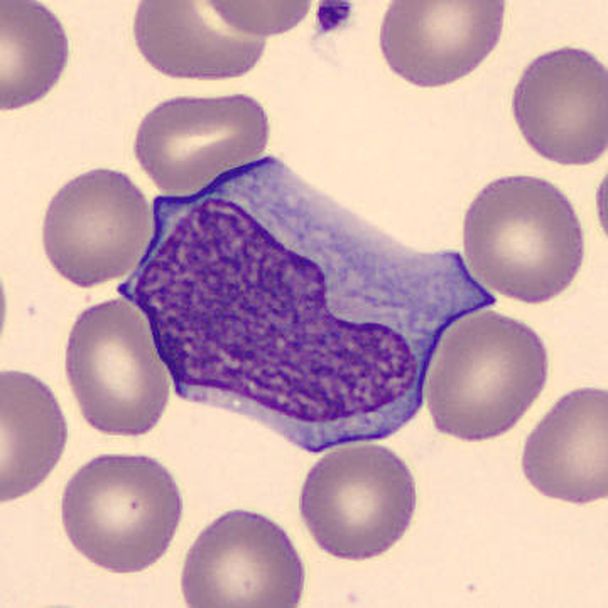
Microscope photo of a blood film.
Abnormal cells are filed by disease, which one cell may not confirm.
Classified as a hyperbasophilic/activated lymphocyte.